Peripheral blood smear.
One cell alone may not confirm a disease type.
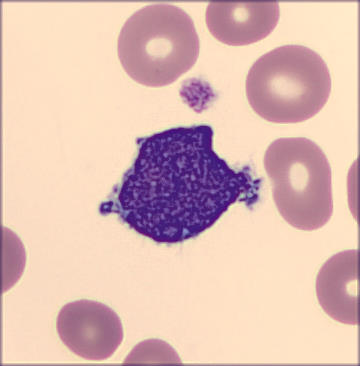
This is a lymphoblast.